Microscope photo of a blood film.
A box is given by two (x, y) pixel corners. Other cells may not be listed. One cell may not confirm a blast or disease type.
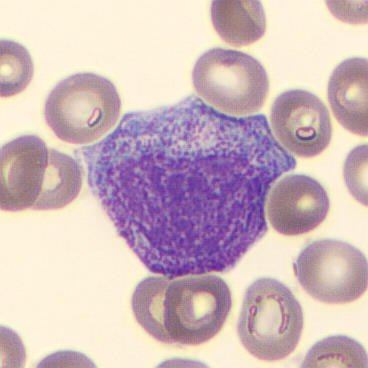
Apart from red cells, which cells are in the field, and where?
Promyelocyte: (83, 87)-(291, 286)